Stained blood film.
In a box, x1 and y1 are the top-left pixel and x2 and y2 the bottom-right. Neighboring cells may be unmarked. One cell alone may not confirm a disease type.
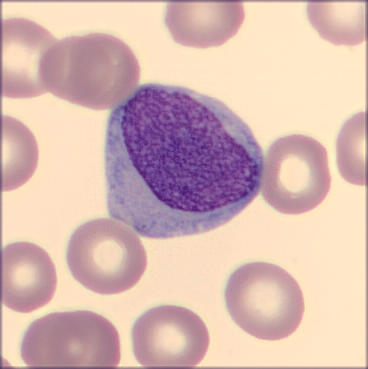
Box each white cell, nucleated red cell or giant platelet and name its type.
Monoblast: x1=100 y1=81 x2=263 y2=239